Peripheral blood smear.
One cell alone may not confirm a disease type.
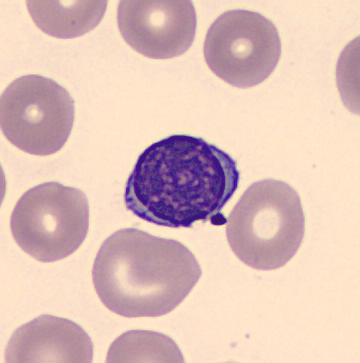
The cell is a chronic lymphocytic leukemia cell.